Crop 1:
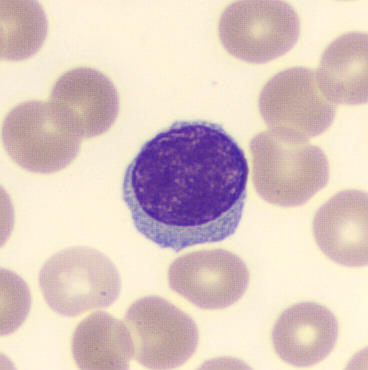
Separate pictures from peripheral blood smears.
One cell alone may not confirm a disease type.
Marginal zone lymphoma cell.
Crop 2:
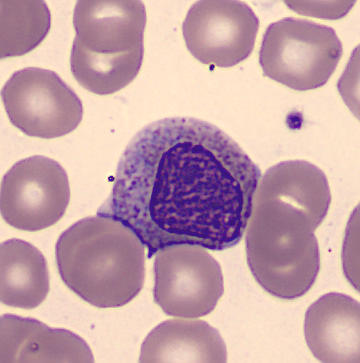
Myelocyte.